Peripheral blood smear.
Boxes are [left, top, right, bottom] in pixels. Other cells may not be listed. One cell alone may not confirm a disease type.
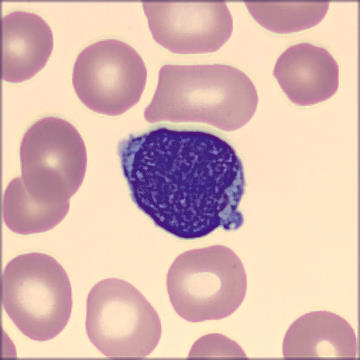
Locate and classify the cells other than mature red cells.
Lymphoblast: [119, 123, 247, 241]